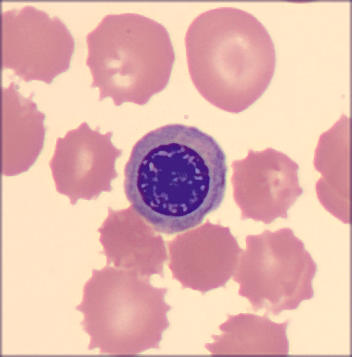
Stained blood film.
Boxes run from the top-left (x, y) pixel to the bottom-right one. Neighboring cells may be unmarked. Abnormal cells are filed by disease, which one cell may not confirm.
(124, 121) to (228, 233): erythroblast